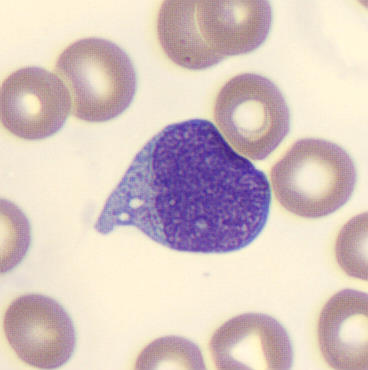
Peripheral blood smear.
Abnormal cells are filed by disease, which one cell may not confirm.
Myeloblast.